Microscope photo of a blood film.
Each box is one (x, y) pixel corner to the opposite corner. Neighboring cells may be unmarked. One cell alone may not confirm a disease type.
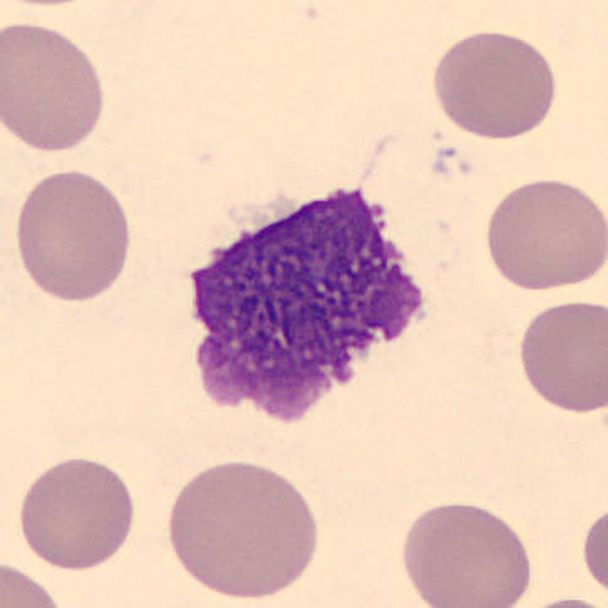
Lysed cell: (189, 188) to (423, 425)